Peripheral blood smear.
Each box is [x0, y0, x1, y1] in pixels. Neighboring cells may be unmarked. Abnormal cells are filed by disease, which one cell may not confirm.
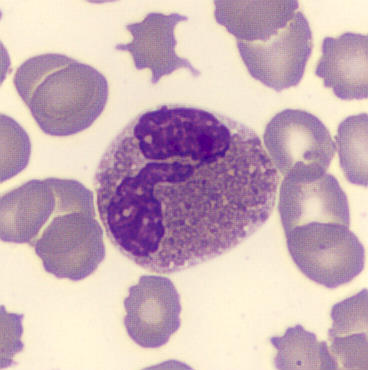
Eosinophil: [92, 100, 279, 277]